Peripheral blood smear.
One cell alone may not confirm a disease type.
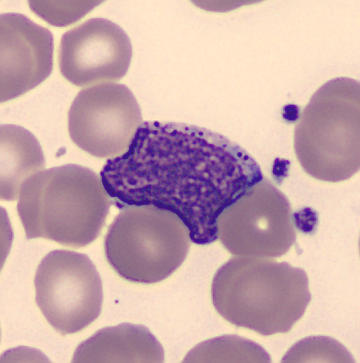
This is a basophil.